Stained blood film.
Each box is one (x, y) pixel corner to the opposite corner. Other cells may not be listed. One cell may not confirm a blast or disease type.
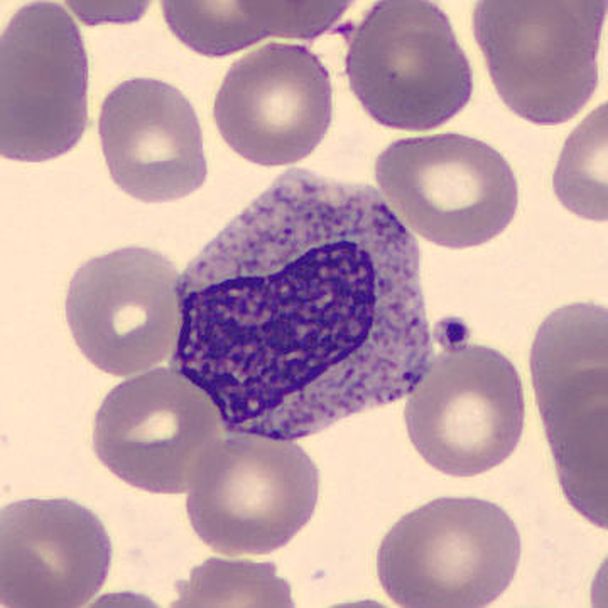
(167, 169) to (433, 444): metamyelocyte